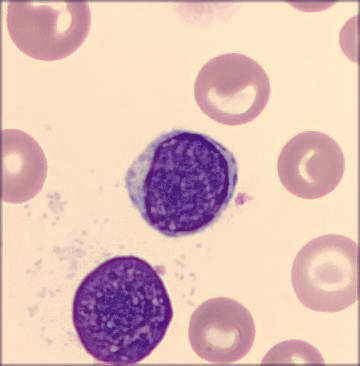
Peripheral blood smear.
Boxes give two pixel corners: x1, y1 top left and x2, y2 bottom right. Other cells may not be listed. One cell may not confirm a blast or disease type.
x1=71 y1=252 x2=172 y2=363: chronic lymphocytic leukemia cell
x1=125 y1=126 x2=238 y2=238: chronic lymphocytic leukemia cell